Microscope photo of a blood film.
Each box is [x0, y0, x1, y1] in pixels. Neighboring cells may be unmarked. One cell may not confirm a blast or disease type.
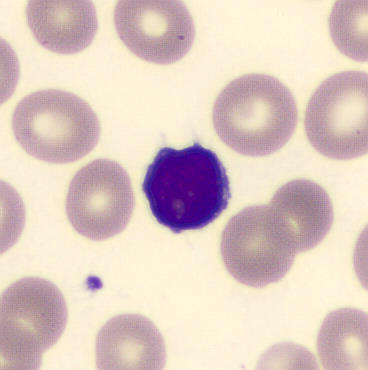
[141, 140, 232, 234]: lymphocyte